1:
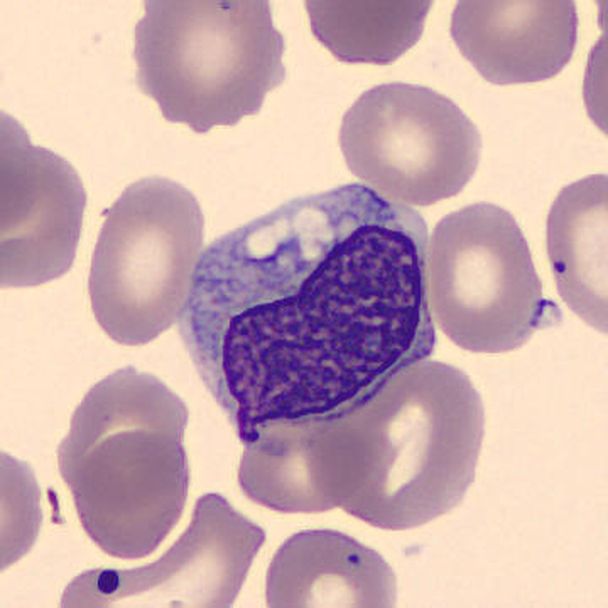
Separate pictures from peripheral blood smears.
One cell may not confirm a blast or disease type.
Monocyte.
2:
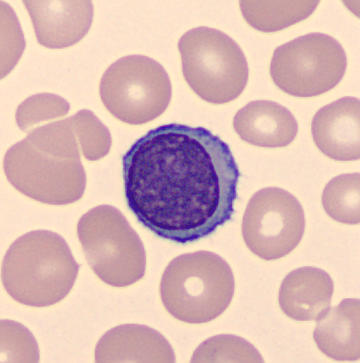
Lymphocyte.
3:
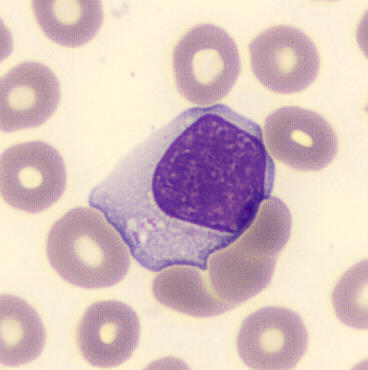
Hyperbasophilic/activated lymphocyte.